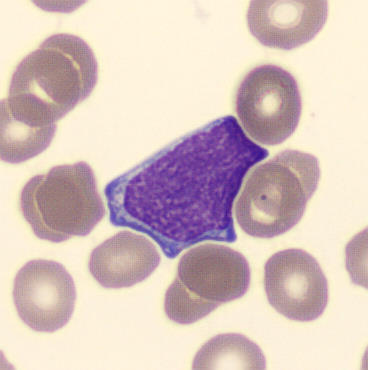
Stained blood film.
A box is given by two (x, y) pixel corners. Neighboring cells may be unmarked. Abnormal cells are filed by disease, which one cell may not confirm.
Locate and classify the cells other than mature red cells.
Lymphoblast: (101, 114)-(268, 259)